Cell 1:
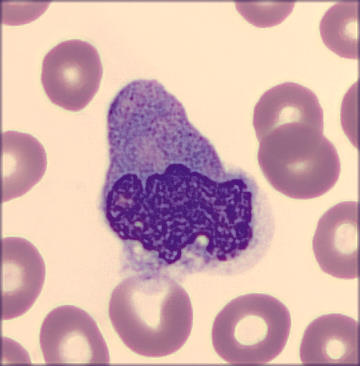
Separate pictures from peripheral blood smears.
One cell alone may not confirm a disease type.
Monocyte.
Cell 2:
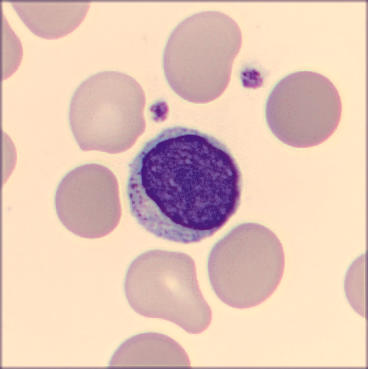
Large granular lymphocyte.